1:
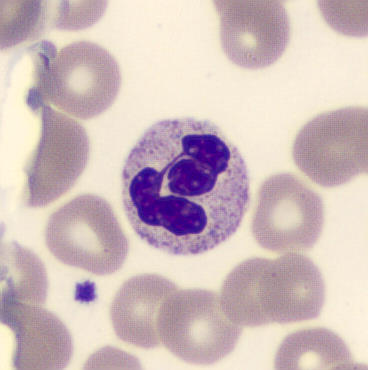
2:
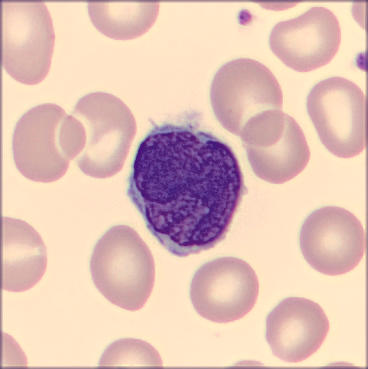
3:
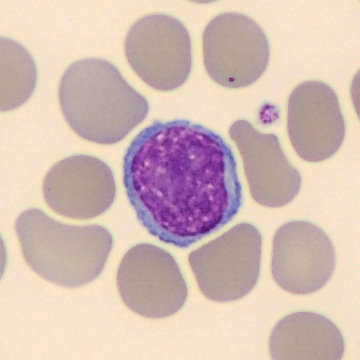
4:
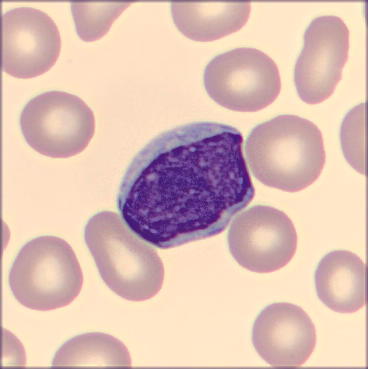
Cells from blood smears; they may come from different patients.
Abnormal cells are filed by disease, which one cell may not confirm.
1: neutrophil
2: Sézary cell
3: hyperbasophilic/activated lymphocyte
4: chronic lymphocytic leukemia cell